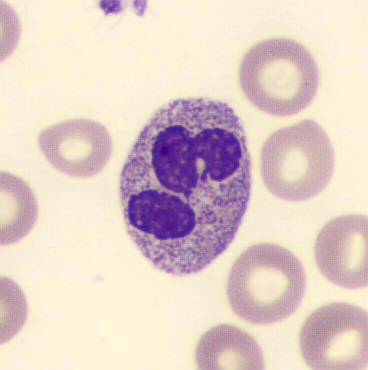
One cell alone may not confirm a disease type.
Microscope photo of a blood film.
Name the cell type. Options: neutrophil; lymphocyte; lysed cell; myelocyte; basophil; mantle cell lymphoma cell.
This is a neutrophil.